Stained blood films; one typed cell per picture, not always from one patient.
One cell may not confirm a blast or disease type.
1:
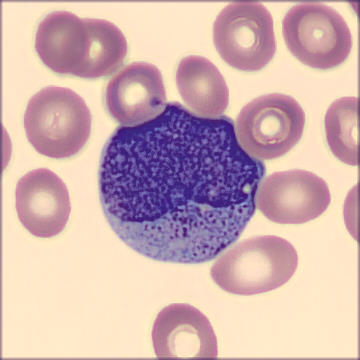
Acute promyelocytic leukemia (AML-M3) cell.
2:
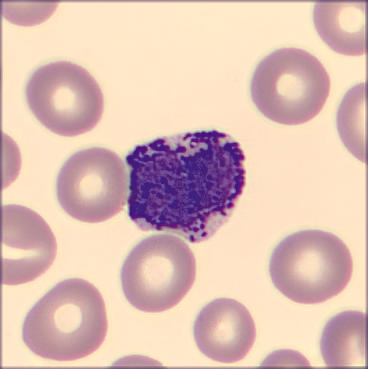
Basophil.
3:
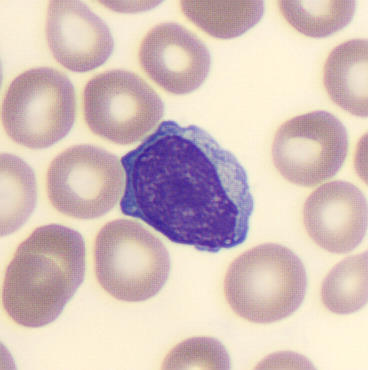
Hyperbasophilic/activated lymphocyte.